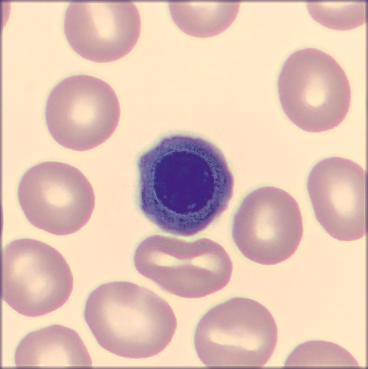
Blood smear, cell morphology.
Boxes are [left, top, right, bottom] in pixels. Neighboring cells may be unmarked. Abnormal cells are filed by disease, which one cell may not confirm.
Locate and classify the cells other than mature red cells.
Erythroblast: [133, 131, 234, 236]